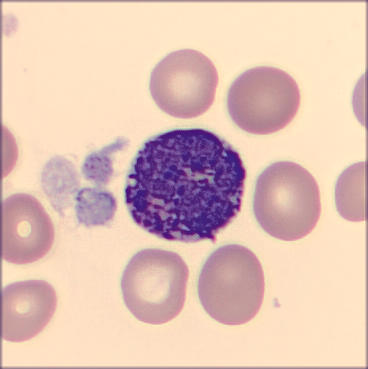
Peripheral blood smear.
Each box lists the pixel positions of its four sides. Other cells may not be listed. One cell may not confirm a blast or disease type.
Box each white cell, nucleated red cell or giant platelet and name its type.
Basophil: left=123, top=125, right=247, bottom=244